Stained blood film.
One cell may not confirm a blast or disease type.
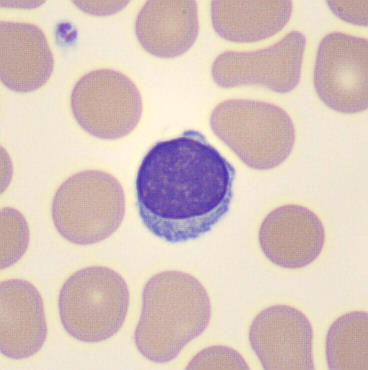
This is a chronic lymphocytic leukemia cell.